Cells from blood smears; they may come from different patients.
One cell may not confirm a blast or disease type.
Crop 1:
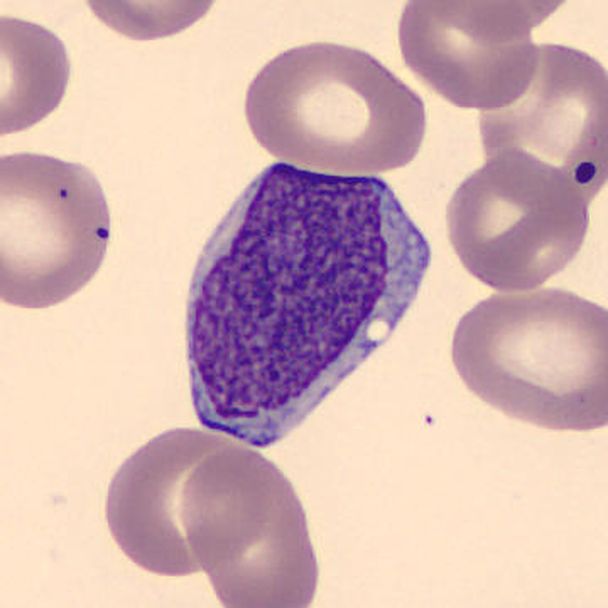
Myeloblast.
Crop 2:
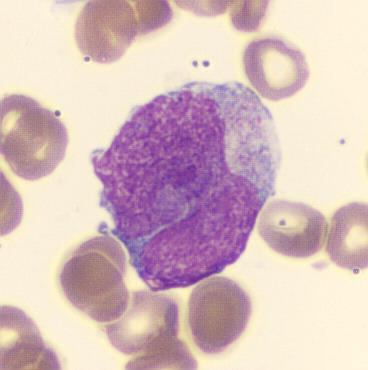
Acute promyelocytic leukemia (AML-M3) cell.
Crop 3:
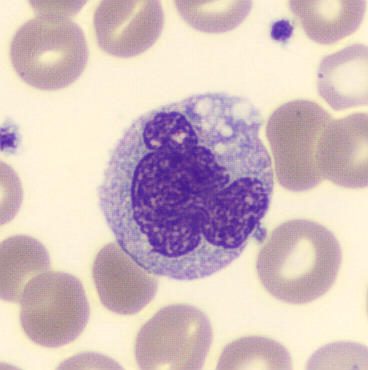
Monocyte.
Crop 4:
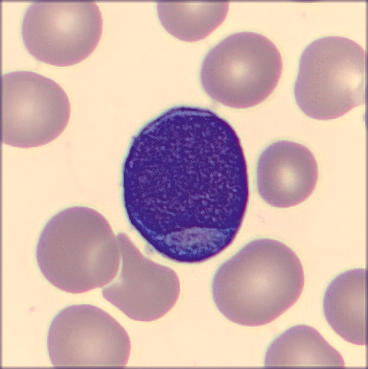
Myeloblast.
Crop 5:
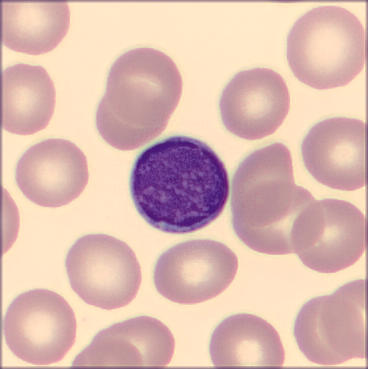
Lymphocyte.
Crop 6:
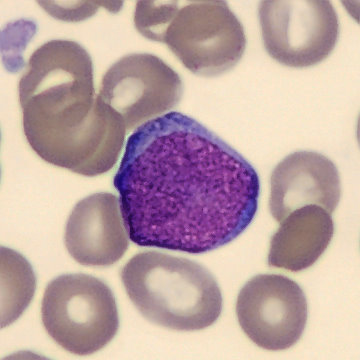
Undifferentiated blast.